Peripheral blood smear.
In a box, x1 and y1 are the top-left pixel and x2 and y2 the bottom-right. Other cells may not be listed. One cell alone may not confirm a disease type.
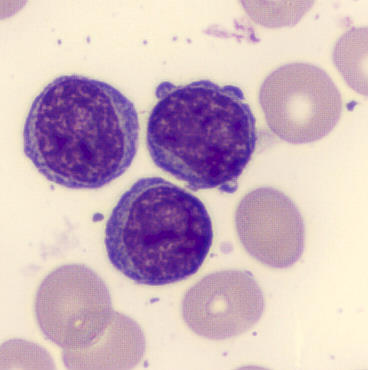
3 cells are marked: lymphoblast (3).
Lymphoblast: x1=20 y1=70 x2=141 y2=193
Lymphoblast: x1=104 y1=174 x2=214 y2=287
Lymphoblast: x1=145 y1=77 x2=258 y2=193